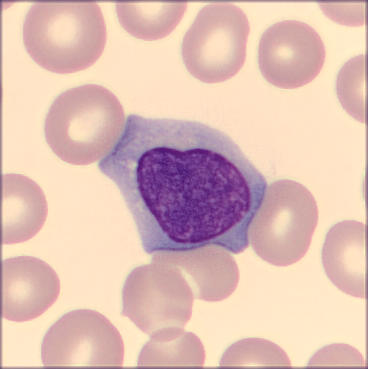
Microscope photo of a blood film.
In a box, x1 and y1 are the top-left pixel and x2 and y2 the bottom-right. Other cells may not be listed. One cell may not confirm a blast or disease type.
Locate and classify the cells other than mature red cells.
Hyperbasophilic/activated lymphocyte: x1=101 y1=116 x2=266 y2=259